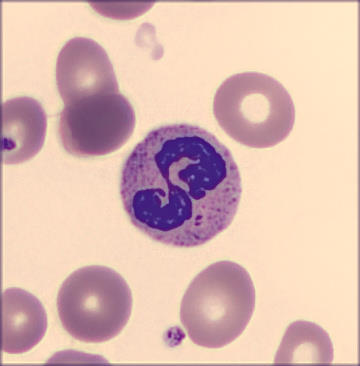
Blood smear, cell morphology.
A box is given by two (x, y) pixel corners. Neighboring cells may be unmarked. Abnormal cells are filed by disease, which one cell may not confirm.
Neutrophil: (118, 121)-(243, 249)